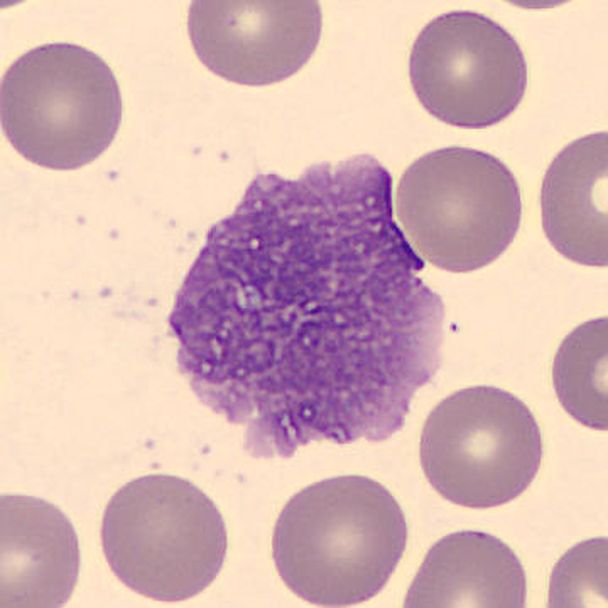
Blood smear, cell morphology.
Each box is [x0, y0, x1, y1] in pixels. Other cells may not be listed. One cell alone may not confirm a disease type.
Lysed cell: [167, 159, 445, 458]